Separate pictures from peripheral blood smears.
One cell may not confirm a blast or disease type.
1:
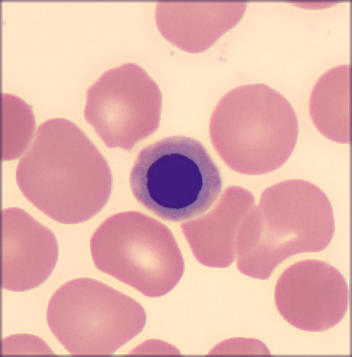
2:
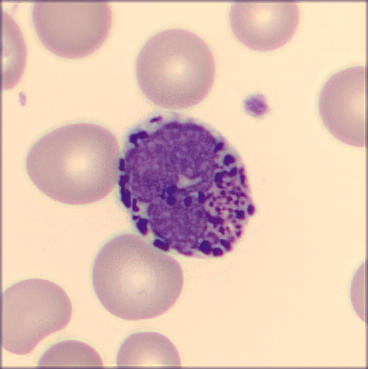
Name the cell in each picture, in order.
1: erythroblast
2: basophil